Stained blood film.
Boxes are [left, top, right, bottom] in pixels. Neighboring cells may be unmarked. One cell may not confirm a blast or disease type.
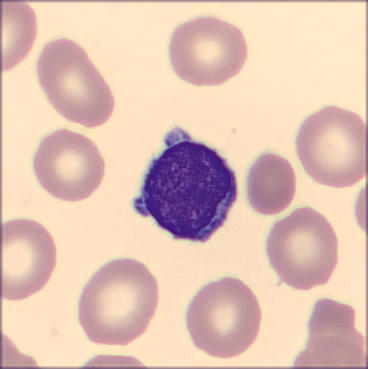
Chronic lymphocytic leukemia cell: [134, 126, 237, 243]